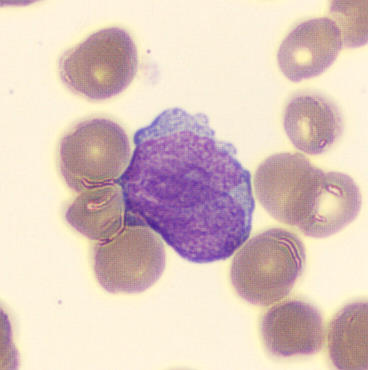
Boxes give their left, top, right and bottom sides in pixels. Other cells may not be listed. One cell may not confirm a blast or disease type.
Microscope photo of a blood film.
Acute promyelocytic leukemia (AML-M3) cell: left=119, top=105, right=259, bottom=266